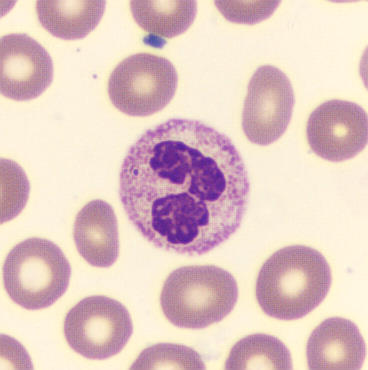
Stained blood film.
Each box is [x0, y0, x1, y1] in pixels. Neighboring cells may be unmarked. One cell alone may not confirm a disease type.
Neutrophil: [115, 115, 253, 260]